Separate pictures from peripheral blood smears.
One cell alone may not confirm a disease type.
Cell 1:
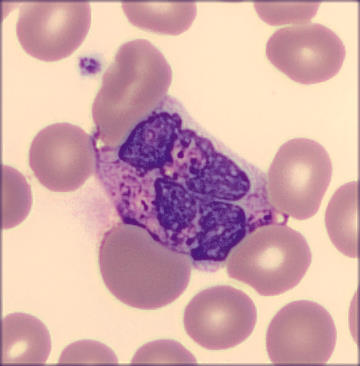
Basophil.
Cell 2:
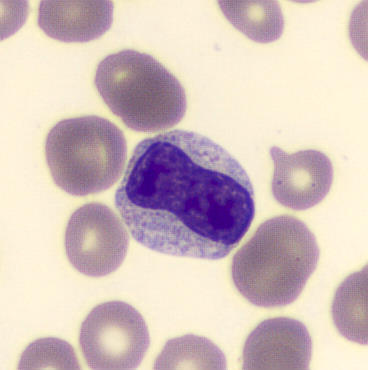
Metamyelocyte.
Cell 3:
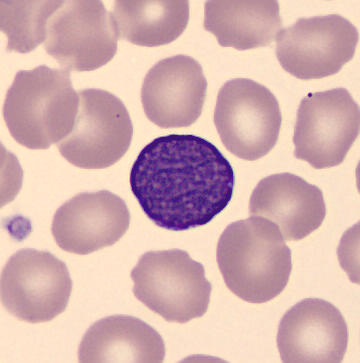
Follicular lymphoma cell.
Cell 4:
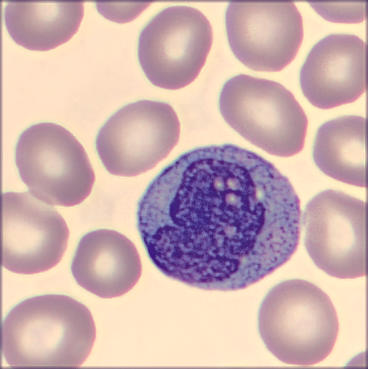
Monocyte.
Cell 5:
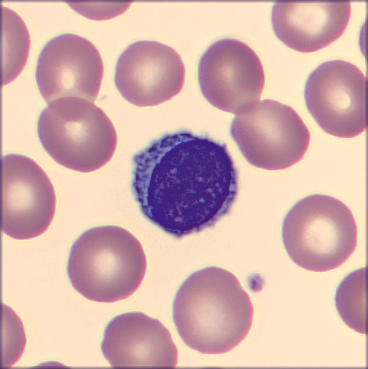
Lymphocyte.
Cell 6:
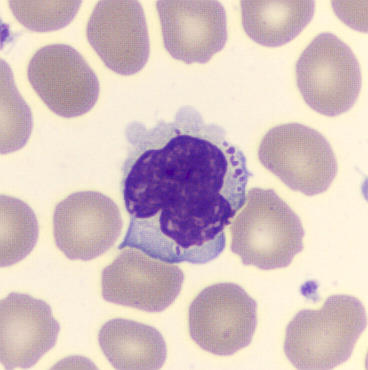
Large granular lymphocyte.